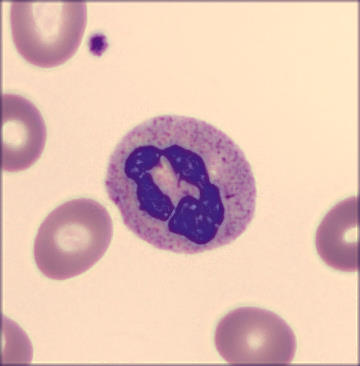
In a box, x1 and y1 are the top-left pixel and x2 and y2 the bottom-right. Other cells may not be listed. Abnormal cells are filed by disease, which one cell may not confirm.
Stained blood film.
Neutrophil: x1=103 y1=114 x2=255 y2=257